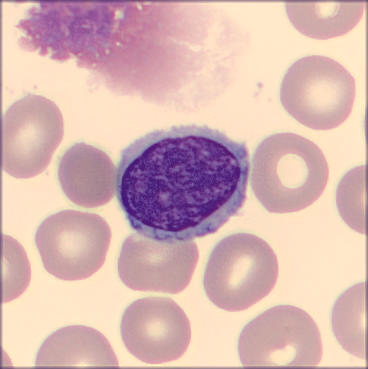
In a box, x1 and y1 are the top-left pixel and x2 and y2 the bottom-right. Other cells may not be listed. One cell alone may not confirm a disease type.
Blood smear, cell morphology.
x1=37 y1=0 x2=221 y2=108: lysed cell
x1=116 y1=121 x2=249 y2=244: chronic lymphocytic leukemia cell